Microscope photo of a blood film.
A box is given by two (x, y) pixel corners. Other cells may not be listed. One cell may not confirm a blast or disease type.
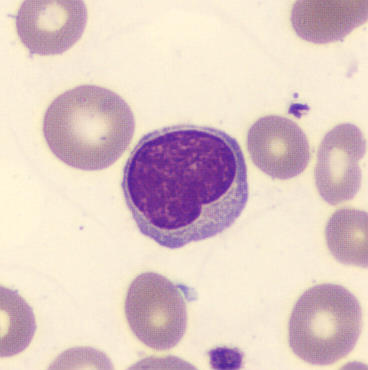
Large granular lymphocyte: (121, 121)-(251, 250)